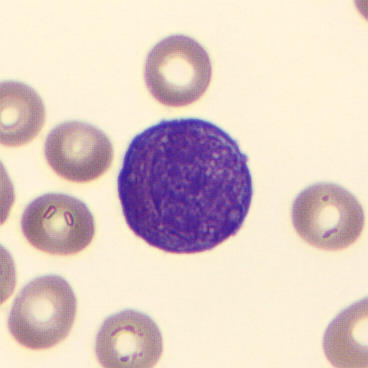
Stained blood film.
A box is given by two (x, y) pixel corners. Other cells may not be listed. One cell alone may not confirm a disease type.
Acute promyelocytic leukemia (AML-M3) cell: (113, 114)-(258, 258)